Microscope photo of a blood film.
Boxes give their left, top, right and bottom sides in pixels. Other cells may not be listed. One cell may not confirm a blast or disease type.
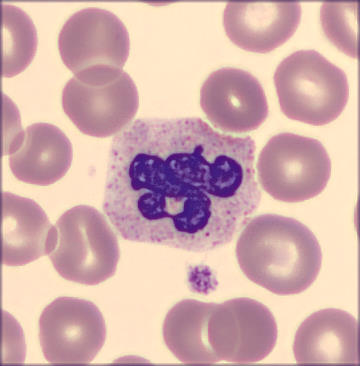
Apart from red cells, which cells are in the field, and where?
Neutrophil: left=101, top=114, right=259, bottom=255